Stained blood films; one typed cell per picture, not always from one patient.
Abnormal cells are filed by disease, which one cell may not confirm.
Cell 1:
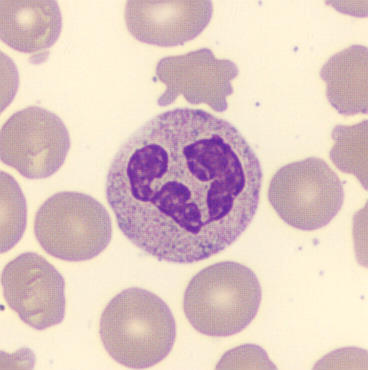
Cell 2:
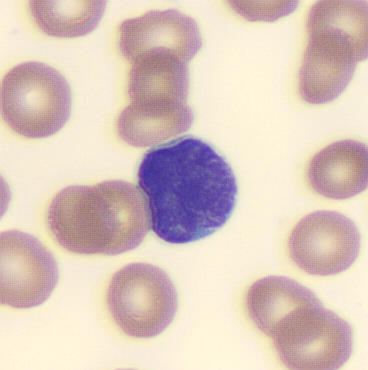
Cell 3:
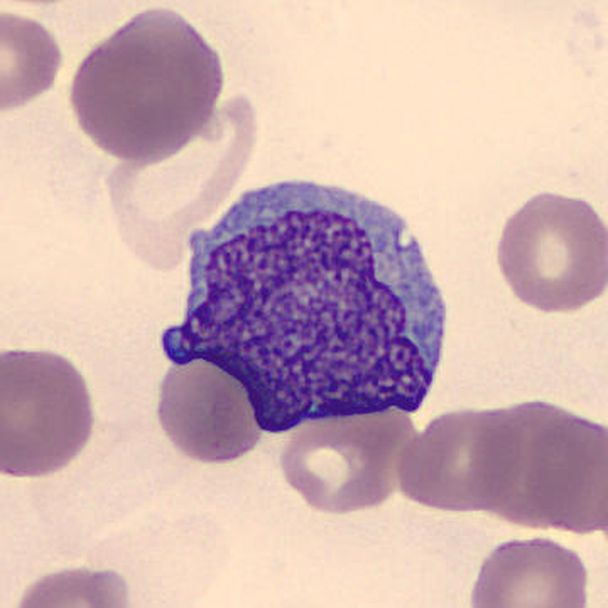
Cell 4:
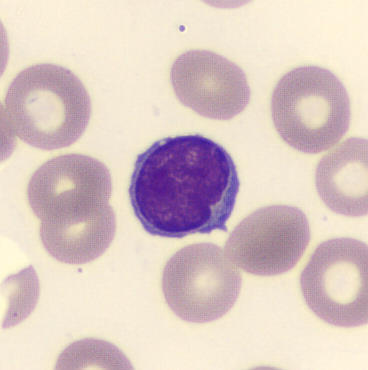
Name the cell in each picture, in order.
Cell 1: neutrophil
Cell 2: lymphoblast
Cell 3: myeloblast
Cell 4: lymphocyte